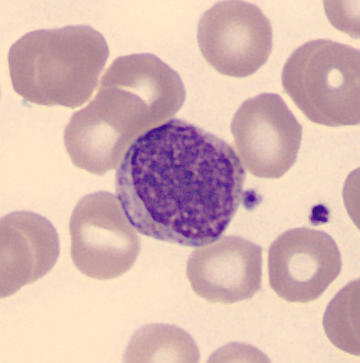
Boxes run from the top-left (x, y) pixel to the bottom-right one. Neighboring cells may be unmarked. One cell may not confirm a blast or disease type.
Peripheral blood smear.
(114, 117) to (245, 247): myelocyte